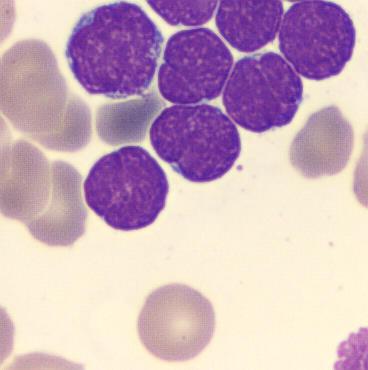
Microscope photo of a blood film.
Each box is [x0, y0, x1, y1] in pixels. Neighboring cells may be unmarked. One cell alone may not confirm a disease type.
Follicular lymphoma cell: [63, 0, 124, 86]
Follicular lymphoma cell: [83, 144, 169, 231]
Follicular lymphoma cell: [148, 102, 242, 183]
Follicular lymphoma cell: [153, 34, 230, 113]
Follicular lymphoma cell: [222, 51, 305, 132]
5 cells are marked: follicular lymphoma cell (5).